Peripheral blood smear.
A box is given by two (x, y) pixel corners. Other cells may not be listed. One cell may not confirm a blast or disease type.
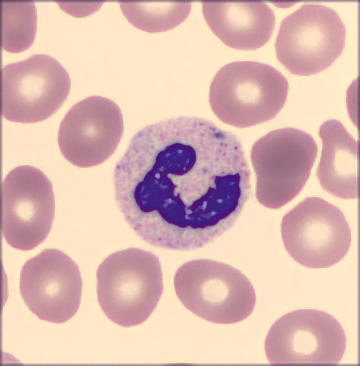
(112, 115)-(252, 253): neutrophil